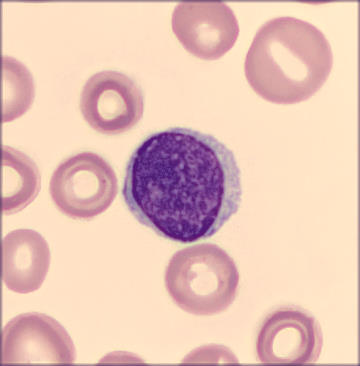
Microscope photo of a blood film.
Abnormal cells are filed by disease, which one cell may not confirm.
The cell is a chronic lymphocytic leukemia cell.